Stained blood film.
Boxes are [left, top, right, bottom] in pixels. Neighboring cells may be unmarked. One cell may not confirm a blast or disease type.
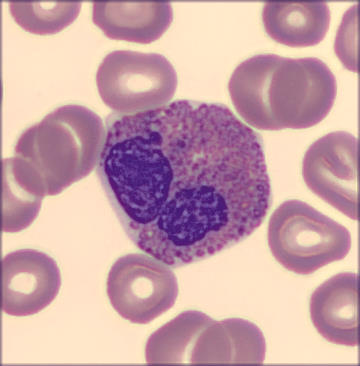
Eosinophil: [96, 95, 273, 268]